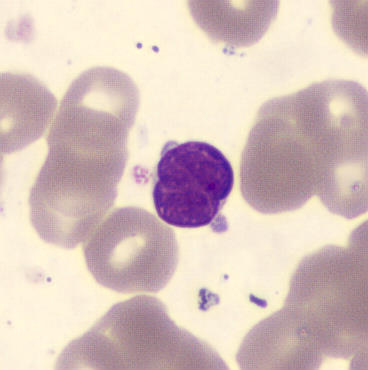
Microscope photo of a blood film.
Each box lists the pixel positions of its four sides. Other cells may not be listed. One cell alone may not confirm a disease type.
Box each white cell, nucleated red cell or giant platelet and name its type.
Sézary cell: left=151, top=136, right=234, bottom=228